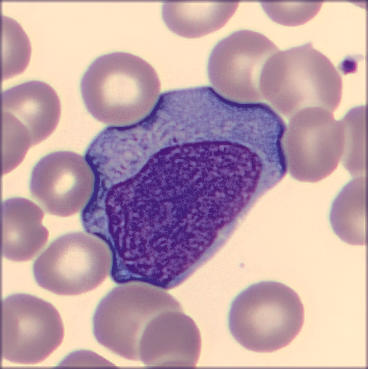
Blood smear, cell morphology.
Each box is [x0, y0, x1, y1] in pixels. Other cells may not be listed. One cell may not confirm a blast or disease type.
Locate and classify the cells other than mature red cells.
Hyperbasophilic/activated lymphocyte: [79, 84, 286, 292]